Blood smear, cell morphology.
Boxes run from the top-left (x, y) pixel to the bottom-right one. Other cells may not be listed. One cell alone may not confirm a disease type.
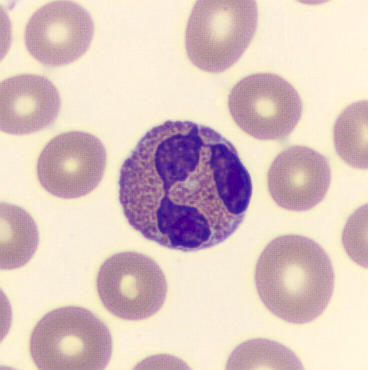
Eosinophil: (114, 117) to (255, 253)